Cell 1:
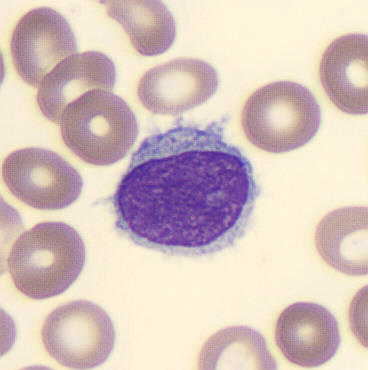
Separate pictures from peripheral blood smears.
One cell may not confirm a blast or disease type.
Mantle cell lymphoma cell.
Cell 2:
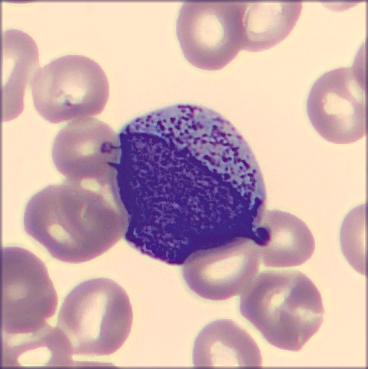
Myelocyte.
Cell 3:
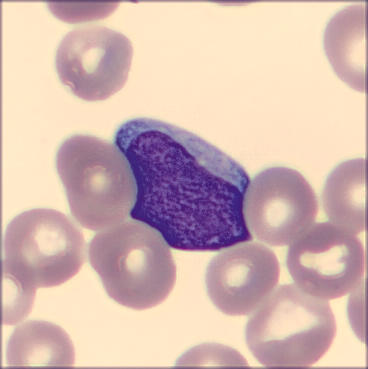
Monoblast.
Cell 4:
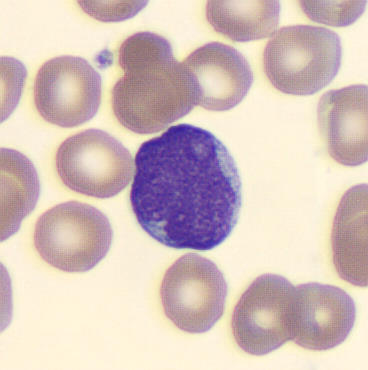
Undifferentiated blast.